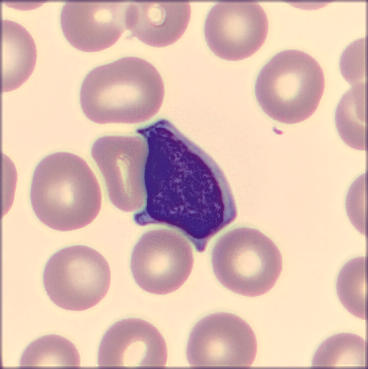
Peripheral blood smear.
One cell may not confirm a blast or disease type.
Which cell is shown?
The cell is a chronic lymphocytic leukemia cell.